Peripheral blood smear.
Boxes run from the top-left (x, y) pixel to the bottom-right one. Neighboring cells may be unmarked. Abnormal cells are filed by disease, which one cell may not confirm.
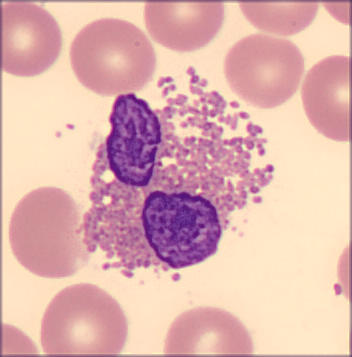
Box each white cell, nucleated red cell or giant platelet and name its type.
Eosinophil: (84, 68) to (267, 273)